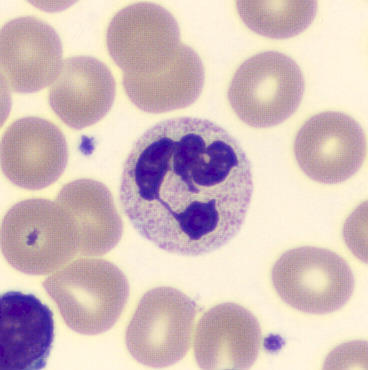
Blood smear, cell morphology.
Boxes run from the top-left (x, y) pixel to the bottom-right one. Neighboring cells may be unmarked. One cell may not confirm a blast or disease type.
(118, 113) to (257, 260): neutrophil